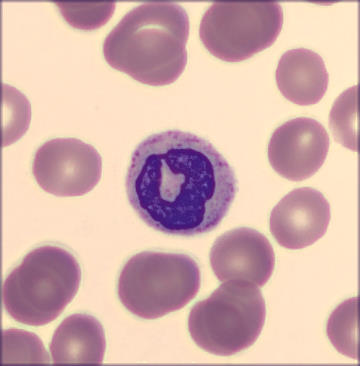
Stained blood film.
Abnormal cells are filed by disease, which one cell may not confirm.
This is a neutrophil.